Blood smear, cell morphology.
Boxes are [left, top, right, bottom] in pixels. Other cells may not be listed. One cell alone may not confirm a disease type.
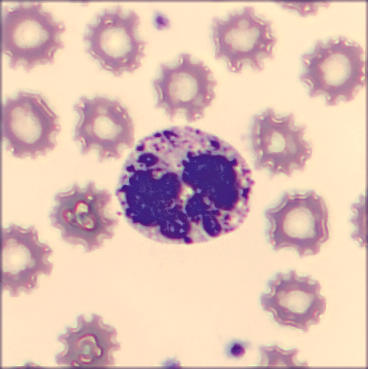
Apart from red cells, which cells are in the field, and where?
Basophil: [117, 124, 255, 246]